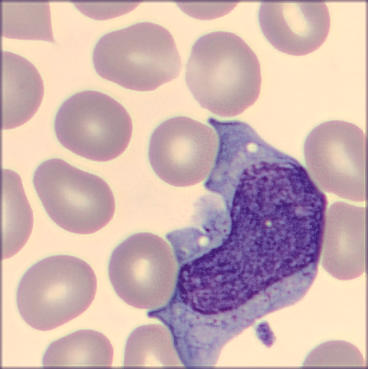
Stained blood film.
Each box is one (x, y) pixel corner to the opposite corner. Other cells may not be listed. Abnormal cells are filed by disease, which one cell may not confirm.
Monocyte: (156, 119) to (326, 361)